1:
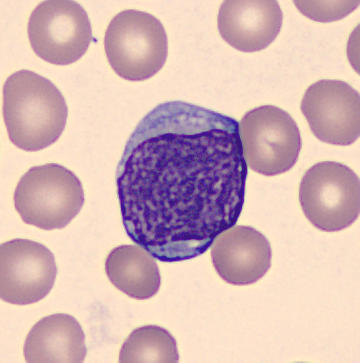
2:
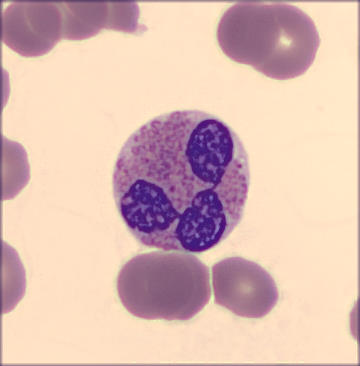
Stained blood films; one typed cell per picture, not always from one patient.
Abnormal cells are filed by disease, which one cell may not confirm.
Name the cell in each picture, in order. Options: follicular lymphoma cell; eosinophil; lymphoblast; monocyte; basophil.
1: lymphoblast
2: eosinophil